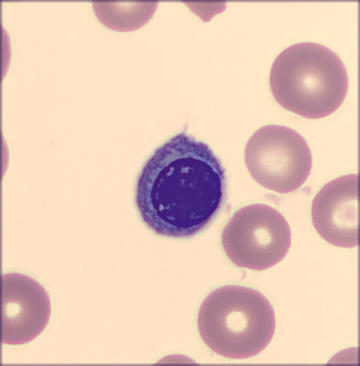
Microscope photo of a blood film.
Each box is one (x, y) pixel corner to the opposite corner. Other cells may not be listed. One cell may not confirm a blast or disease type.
Erythroblast: (132, 132) to (227, 238)